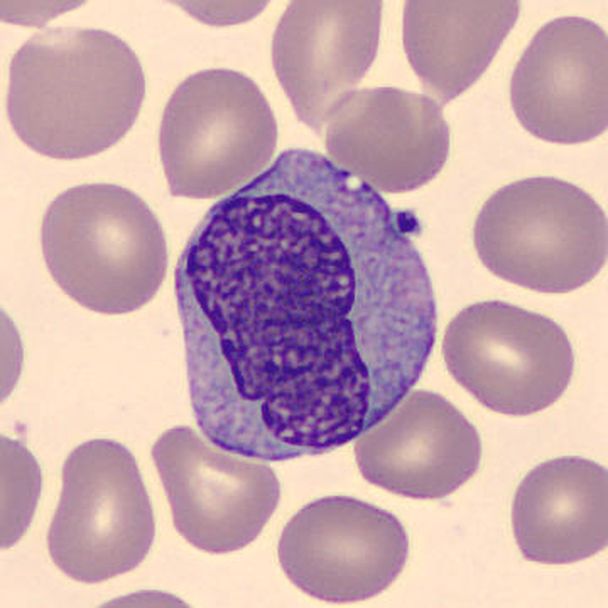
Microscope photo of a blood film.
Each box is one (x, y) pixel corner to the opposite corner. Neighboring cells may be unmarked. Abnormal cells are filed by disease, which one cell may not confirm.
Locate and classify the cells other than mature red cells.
Monocyte: (174, 147) to (437, 467)